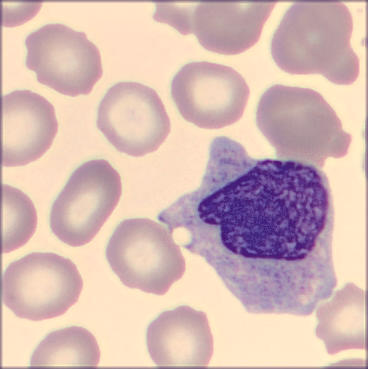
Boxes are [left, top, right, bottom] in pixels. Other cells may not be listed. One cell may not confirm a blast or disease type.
Blood smear, cell morphology.
[157, 141, 339, 317]: monocyte